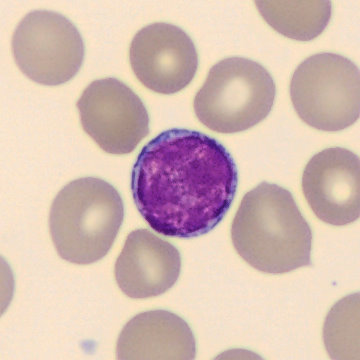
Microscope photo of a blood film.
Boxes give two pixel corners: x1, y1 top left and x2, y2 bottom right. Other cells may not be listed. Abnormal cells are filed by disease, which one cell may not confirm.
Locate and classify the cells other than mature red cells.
Chronic lymphocytic leukemia cell: x1=128 y1=124 x2=241 y2=242